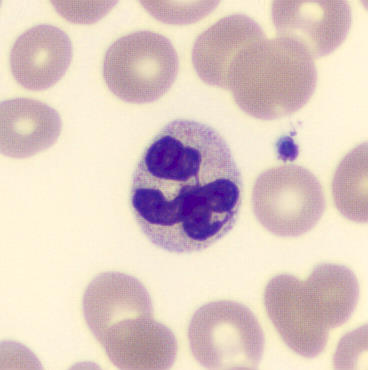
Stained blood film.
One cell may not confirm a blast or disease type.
Neutrophil.